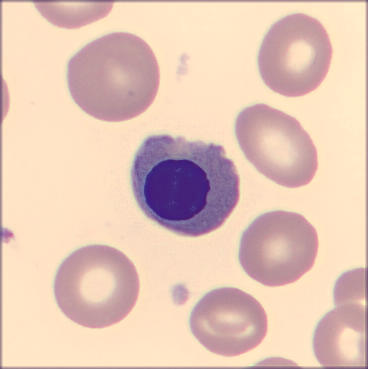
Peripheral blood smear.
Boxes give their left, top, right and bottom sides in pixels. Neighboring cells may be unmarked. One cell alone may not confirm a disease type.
Erythroblast: left=129, top=133, right=240, bottom=238